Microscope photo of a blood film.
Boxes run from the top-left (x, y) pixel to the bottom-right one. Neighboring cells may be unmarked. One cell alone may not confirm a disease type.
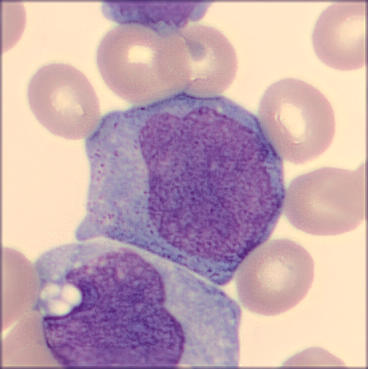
(34, 236) to (241, 368): monoblast
(71, 82) to (288, 287): monoblast